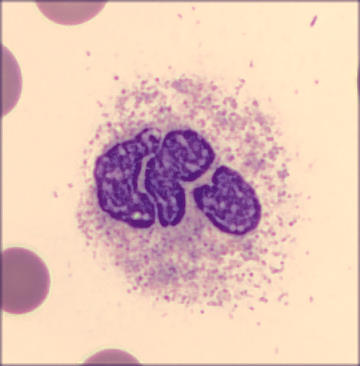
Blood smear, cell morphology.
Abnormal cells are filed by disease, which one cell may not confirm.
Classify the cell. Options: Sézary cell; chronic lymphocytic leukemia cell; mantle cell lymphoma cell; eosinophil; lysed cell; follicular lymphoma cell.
This is a lysed cell.